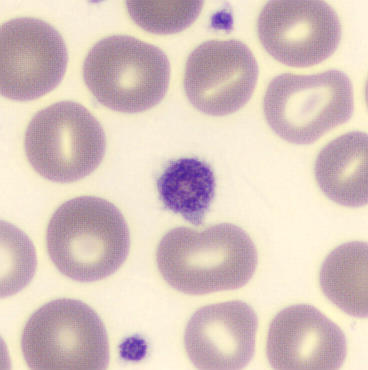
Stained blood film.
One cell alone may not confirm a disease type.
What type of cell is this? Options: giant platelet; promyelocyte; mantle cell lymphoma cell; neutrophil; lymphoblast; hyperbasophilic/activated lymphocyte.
This is a giant platelet.